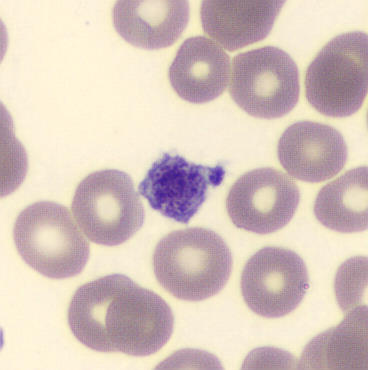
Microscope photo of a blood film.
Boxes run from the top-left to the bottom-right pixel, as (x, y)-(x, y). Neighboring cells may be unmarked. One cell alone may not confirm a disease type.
(137, 152)-(217, 223): giant platelet